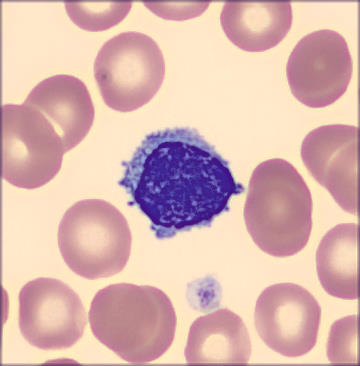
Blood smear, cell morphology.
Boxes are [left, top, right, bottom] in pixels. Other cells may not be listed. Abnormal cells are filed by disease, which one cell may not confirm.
Lymphocyte: [119, 123, 239, 240]